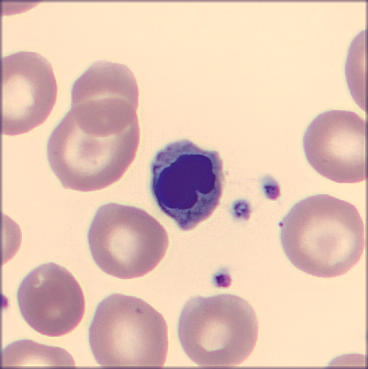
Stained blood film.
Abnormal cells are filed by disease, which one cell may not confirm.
Erythroblast.